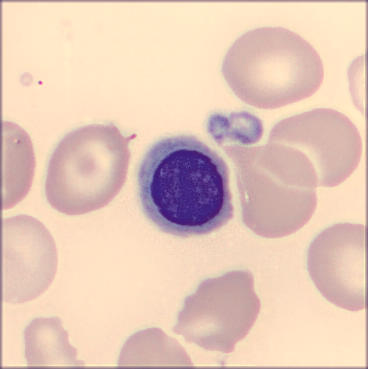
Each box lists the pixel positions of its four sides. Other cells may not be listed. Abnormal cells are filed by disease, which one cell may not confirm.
Blood smear, cell morphology.
left=135, top=133, right=233, bottom=239: erythroblast